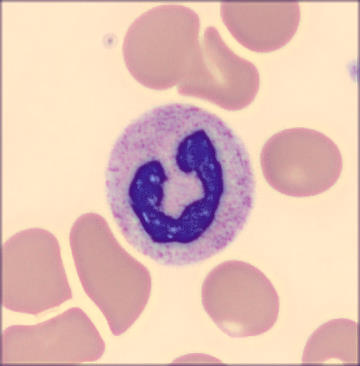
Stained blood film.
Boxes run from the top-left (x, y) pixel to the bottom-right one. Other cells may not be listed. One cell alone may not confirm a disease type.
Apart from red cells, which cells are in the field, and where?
Neutrophil: (101, 101) to (254, 268)